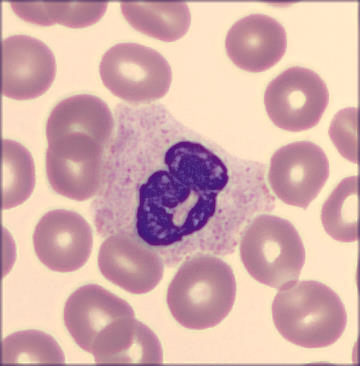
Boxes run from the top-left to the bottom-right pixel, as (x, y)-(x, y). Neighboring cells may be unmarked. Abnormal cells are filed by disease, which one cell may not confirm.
Microscope photo of a blood film.
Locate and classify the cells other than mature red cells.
Neutrophil: (90, 103)-(266, 269)